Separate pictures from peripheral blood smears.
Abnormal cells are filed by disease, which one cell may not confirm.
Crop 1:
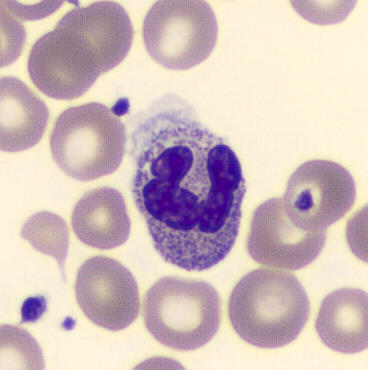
Neutrophil.
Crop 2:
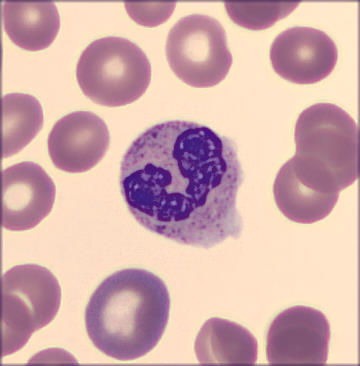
Neutrophil.
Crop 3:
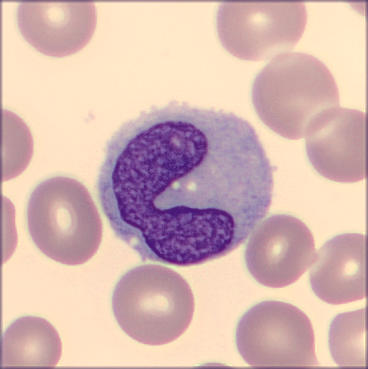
Monocyte.
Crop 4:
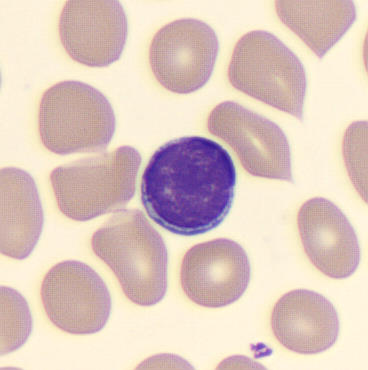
Chronic lymphocytic leukemia cell.